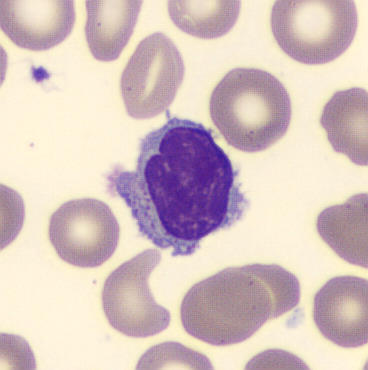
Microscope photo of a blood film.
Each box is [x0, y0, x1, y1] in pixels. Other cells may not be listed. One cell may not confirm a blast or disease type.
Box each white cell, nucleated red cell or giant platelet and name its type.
Lymphocyte: [105, 114, 247, 259]